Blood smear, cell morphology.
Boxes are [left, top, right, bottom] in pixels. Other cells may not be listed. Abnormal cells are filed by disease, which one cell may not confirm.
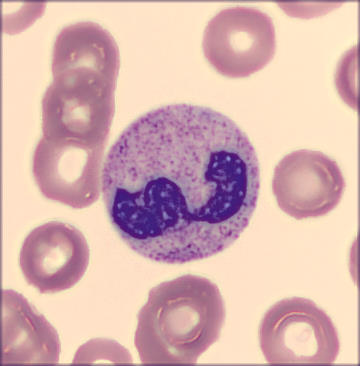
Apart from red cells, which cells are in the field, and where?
Neutrophil: [99, 102, 263, 267]